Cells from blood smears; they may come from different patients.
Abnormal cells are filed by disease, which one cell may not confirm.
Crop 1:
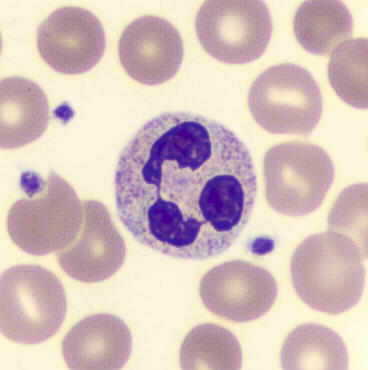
Neutrophil.
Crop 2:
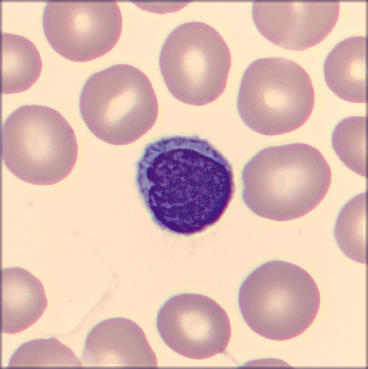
Lymphocyte.
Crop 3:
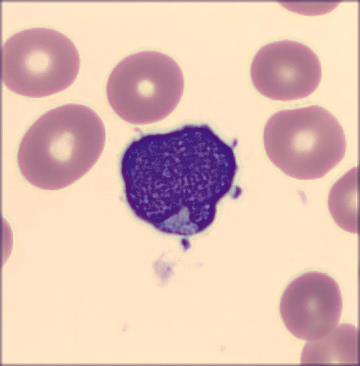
Lymphoblast.
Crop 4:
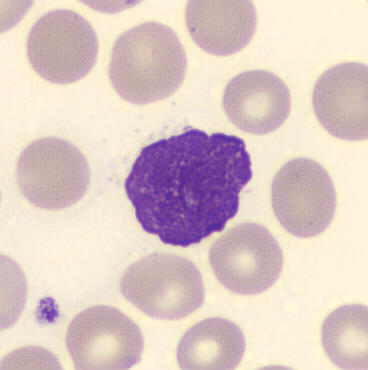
Lysed cell.